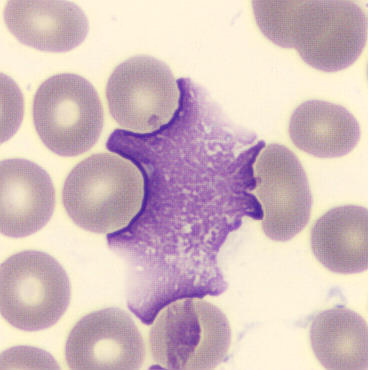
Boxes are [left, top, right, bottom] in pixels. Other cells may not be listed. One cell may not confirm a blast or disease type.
Blood smear, cell morphology.
Lysed cell: [100, 76, 265, 322]